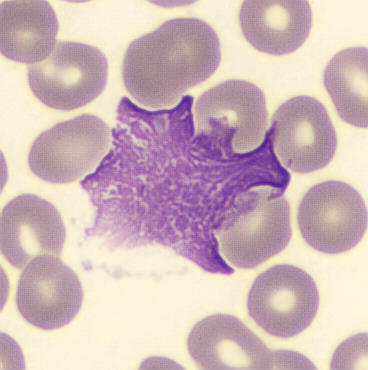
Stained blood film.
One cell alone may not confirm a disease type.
Lysed cell.